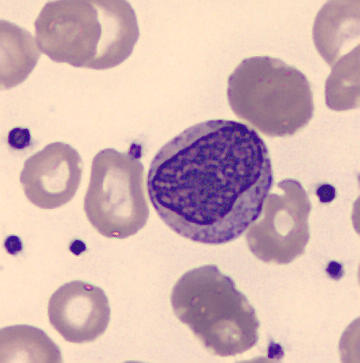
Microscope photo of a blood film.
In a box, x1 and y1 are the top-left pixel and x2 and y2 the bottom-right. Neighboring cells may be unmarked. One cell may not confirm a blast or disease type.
x1=143 y1=116 x2=275 y2=247: metamyelocyte